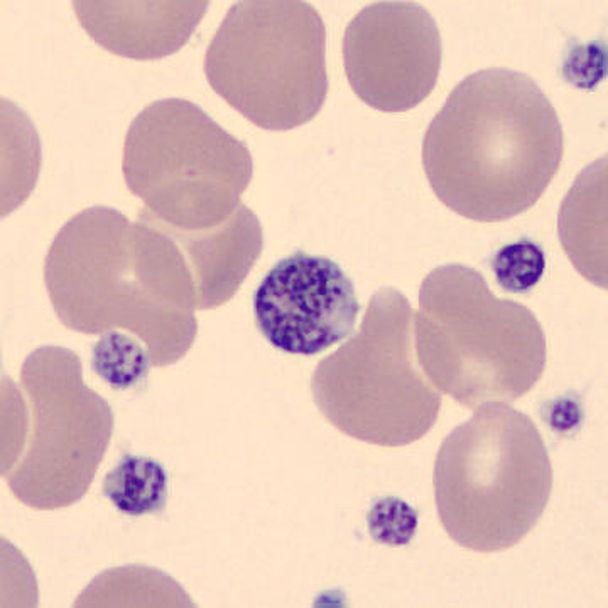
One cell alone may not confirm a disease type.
Peripheral blood smear.
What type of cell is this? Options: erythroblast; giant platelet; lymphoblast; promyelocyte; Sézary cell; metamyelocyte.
Giant platelet.